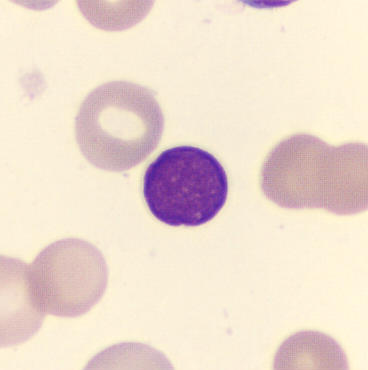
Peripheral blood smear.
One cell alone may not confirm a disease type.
This is a follicular lymphoma cell.